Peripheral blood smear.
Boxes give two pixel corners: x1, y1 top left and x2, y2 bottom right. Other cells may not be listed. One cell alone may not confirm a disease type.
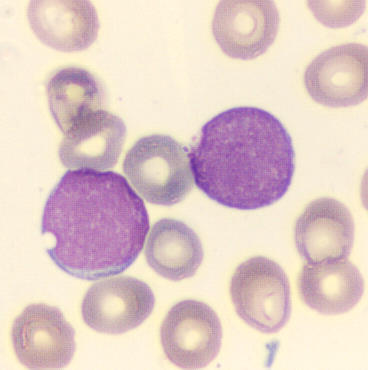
Lymphoblast: x1=38 y1=167 x2=150 y2=283
Lymphoblast: x1=185 y1=101 x2=298 y2=213